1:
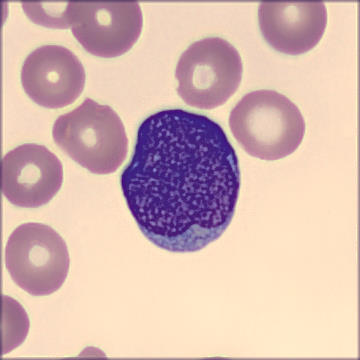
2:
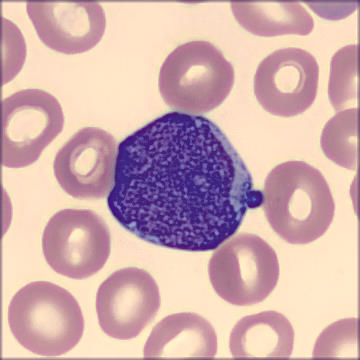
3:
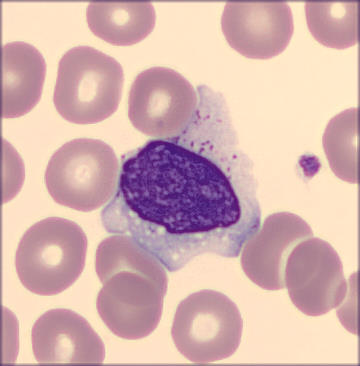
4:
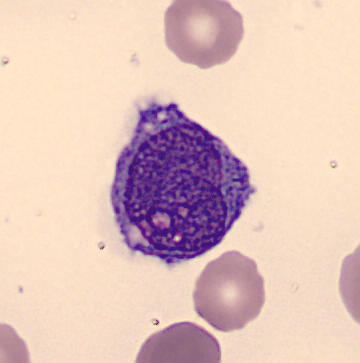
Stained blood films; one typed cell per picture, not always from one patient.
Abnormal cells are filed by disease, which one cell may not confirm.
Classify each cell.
1: undifferentiated blast
2: undifferentiated blast
3: large granular lymphocyte
4: monoblast